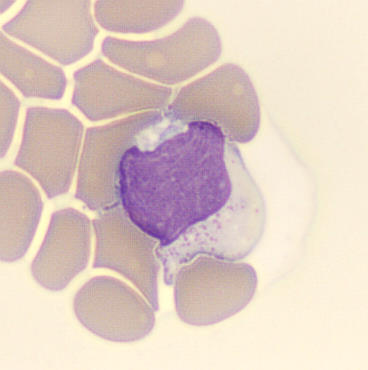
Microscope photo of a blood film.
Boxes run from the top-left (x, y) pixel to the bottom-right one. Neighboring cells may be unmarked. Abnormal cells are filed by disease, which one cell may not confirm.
Large granular lymphocyte: (114, 112) to (236, 266)